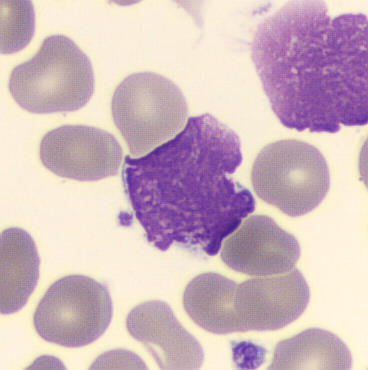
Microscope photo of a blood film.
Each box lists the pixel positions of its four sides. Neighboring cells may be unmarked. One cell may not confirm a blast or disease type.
Lysed cell: left=121, top=113, right=255, bottom=260
Lysed cell: left=251, top=1, right=368, bottom=134